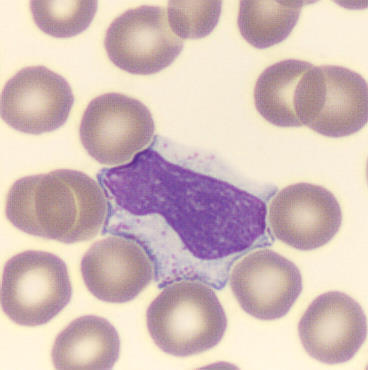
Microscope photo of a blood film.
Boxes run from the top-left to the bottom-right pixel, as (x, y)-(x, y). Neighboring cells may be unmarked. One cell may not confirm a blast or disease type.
(94, 130)-(273, 294): large granular lymphocyte